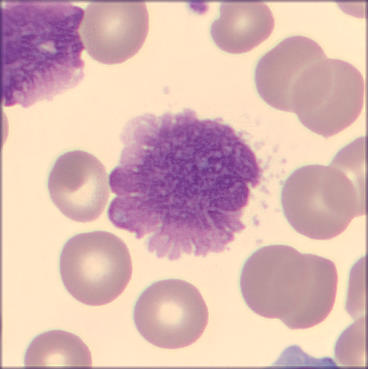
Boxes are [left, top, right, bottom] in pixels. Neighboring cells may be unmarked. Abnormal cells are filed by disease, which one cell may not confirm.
Stained blood film.
Lysed cell: [106, 108, 258, 259]